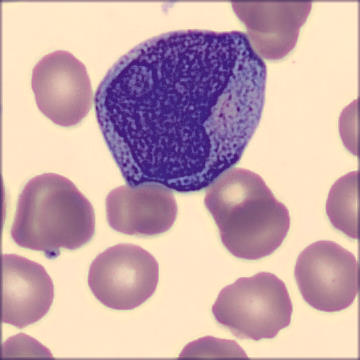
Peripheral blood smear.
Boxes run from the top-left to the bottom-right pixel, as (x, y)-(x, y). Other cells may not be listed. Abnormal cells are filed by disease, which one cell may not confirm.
(92, 27)-(268, 195): acute promyelocytic leukemia (AML-M3) cell